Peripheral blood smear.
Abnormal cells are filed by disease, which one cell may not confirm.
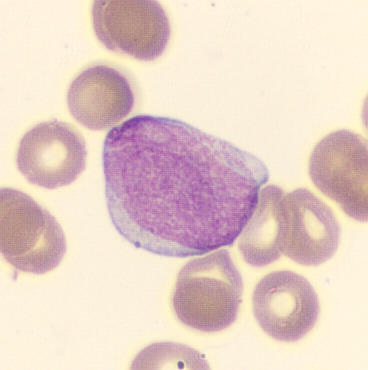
Cell type: acute promyelocytic leukemia (AML-M3) cell.